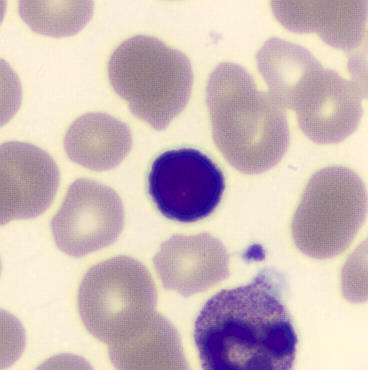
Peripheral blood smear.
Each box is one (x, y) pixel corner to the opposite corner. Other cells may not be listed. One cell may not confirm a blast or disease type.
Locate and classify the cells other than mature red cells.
Chronic lymphocytic leukemia cell: (144, 144) to (225, 224)
Neutrophil: (170, 277) to (293, 370)